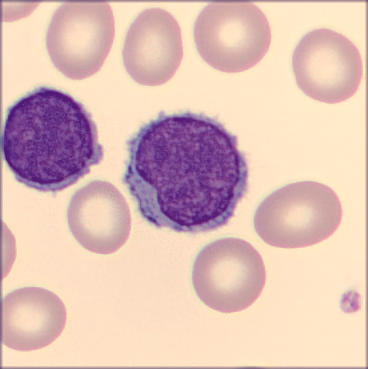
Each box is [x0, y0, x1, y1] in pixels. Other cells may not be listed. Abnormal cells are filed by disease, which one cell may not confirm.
Blood smear, cell morphology.
Marginal zone lymphoma cell: [2, 84, 99, 194]
Marginal zone lymphoma cell: [122, 107, 249, 237]